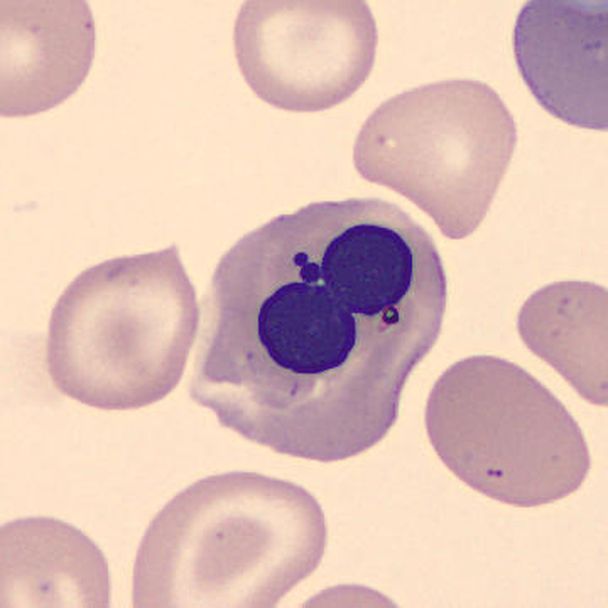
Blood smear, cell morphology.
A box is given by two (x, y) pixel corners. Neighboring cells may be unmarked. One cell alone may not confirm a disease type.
Erythroblast: (192, 195)-(451, 463)